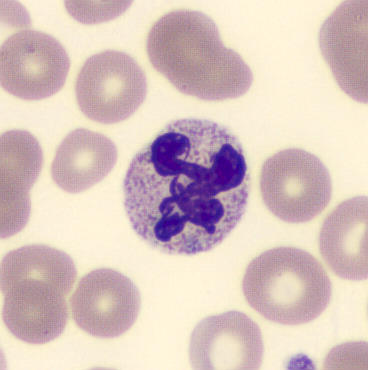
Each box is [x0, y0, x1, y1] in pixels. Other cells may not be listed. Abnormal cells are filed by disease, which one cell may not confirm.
Microscope photo of a blood film.
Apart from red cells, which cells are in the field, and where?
Neutrophil: [121, 116, 254, 260]